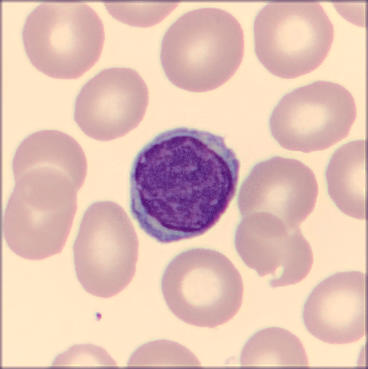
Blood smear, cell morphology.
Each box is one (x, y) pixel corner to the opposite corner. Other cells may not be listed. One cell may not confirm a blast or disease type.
Lymphocyte: (127, 125) to (240, 245)